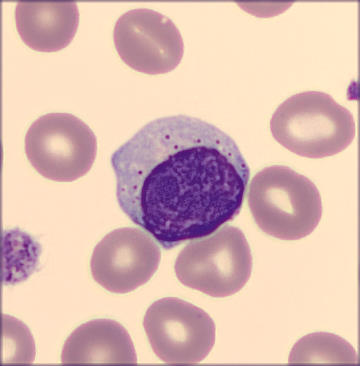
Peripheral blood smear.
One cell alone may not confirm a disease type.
Large granular lymphocyte.